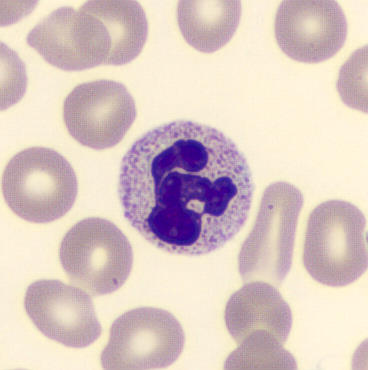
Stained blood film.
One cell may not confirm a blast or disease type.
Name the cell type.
Neutrophil.